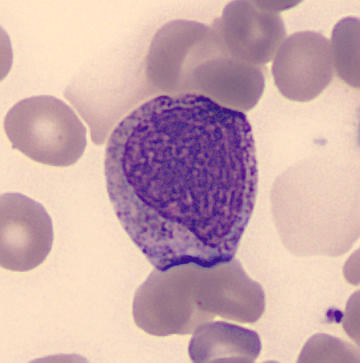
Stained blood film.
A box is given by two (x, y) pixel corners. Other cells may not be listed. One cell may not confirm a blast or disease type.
(102, 92)-(260, 271): myelocyte